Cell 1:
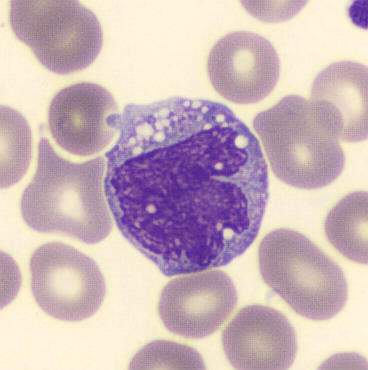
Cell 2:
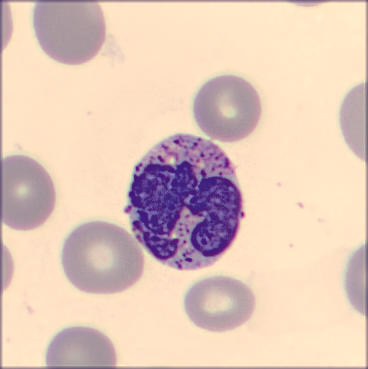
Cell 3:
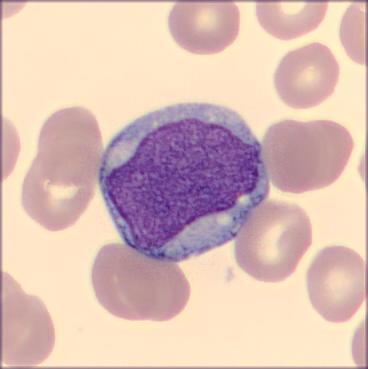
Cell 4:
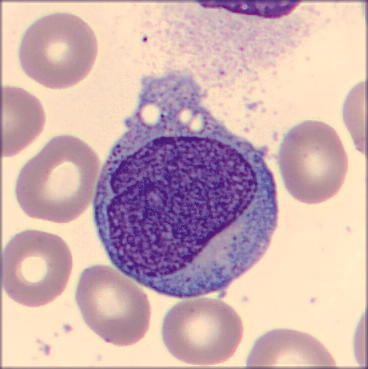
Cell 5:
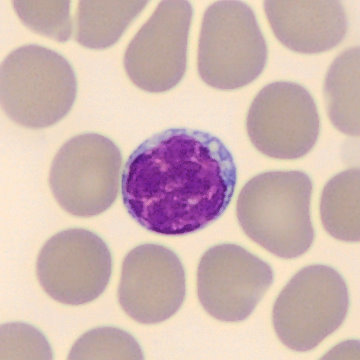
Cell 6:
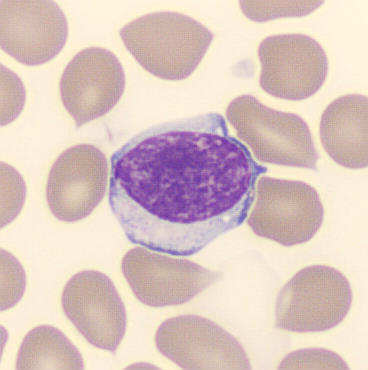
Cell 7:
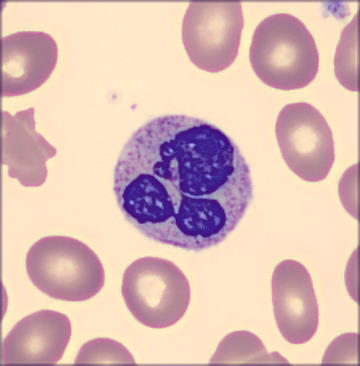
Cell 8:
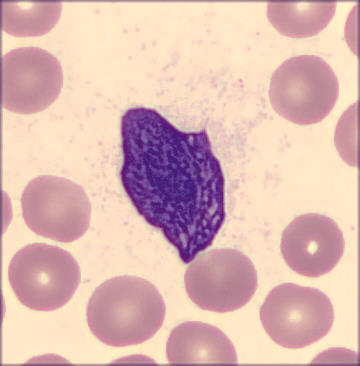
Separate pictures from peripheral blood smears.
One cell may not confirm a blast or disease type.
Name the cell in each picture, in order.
Cell 1: monocyte
Cell 2: basophil
Cell 3: monoblast
Cell 4: monoblast
Cell 5: chronic lymphocytic leukemia cell
Cell 6: hyperbasophilic/activated lymphocyte
Cell 7: neutrophil
Cell 8: lysed cell